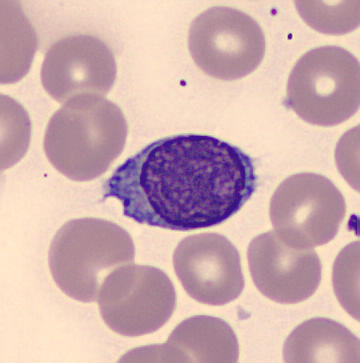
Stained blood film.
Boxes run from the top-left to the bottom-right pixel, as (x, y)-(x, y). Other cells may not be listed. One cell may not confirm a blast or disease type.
Chronic lymphocytic leukemia cell: (104, 131)-(258, 234)